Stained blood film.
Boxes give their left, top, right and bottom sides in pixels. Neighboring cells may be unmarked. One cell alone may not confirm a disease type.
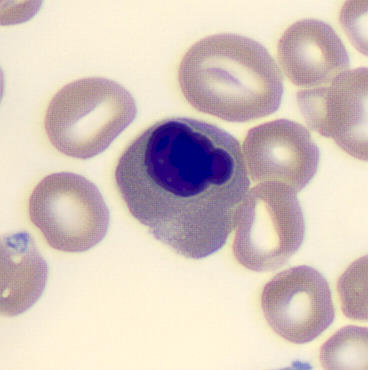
left=113, top=111, right=250, bottom=258: erythroblast